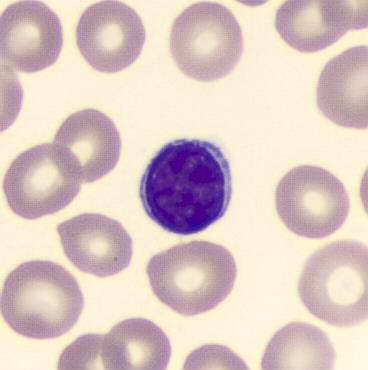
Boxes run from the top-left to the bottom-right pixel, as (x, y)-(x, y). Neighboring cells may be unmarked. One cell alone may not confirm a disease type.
Microscope photo of a blood film.
(137, 134)-(235, 236): marginal zone lymphoma cell